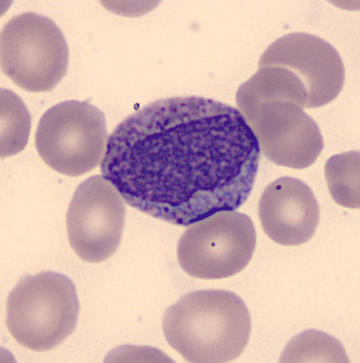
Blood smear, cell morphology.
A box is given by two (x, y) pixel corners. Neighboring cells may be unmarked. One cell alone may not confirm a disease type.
(101, 92)-(261, 226): myelocyte